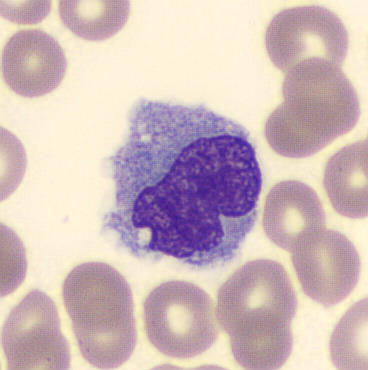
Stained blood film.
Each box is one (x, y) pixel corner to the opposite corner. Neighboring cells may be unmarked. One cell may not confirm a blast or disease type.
Monocyte: (97, 98) to (265, 272)